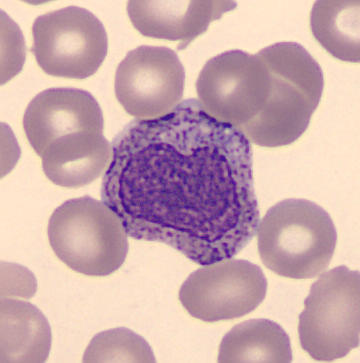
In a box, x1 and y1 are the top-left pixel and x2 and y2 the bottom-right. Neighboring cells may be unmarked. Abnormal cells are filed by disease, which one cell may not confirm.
Microscope photo of a blood film.
x1=100 y1=99 x2=258 y2=265: myelocyte